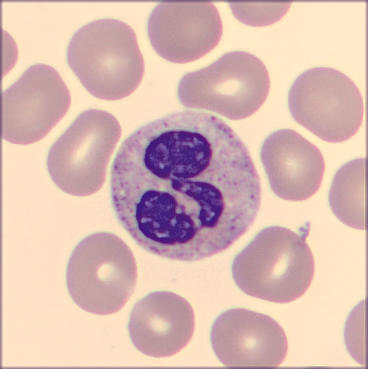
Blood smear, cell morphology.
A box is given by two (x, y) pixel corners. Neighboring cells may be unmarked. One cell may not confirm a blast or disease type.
Neutrophil: (108, 109)-(261, 263)